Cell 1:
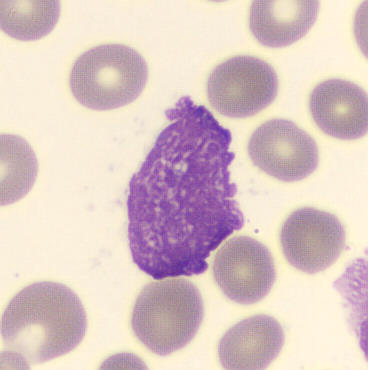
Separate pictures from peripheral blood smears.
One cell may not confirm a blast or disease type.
Lysed cell.
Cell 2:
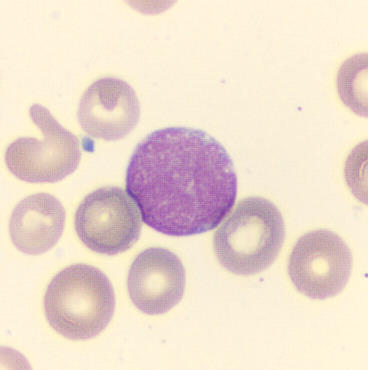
Lymphoblast.